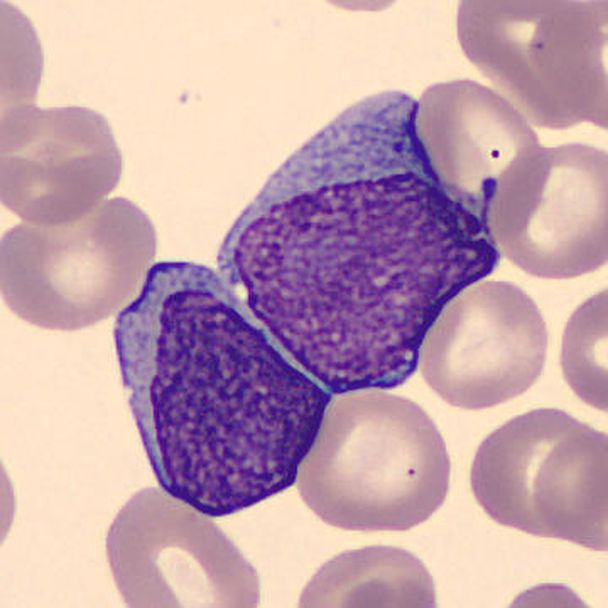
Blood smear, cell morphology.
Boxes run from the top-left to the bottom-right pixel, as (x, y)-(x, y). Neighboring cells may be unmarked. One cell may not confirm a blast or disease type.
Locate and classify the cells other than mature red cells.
Myeloblast: (113, 258)-(332, 518)
Myeloblast: (218, 89)-(495, 397)